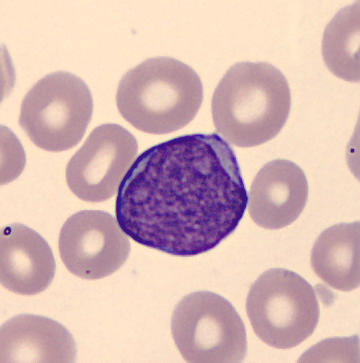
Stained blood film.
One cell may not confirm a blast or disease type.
The cell is a lymphoblast.